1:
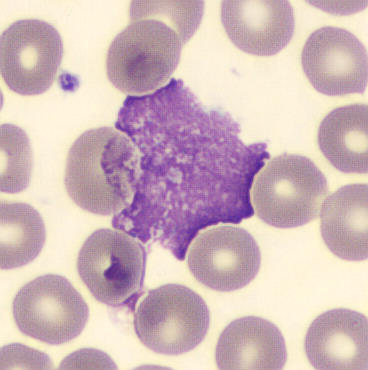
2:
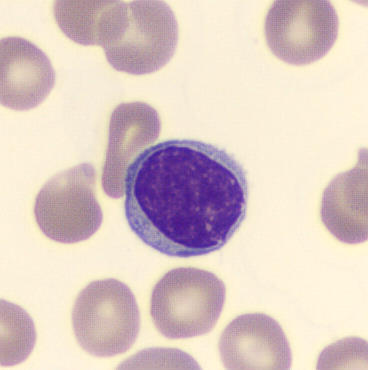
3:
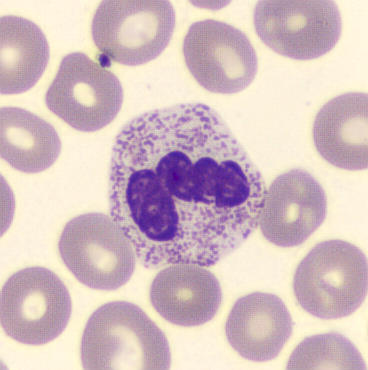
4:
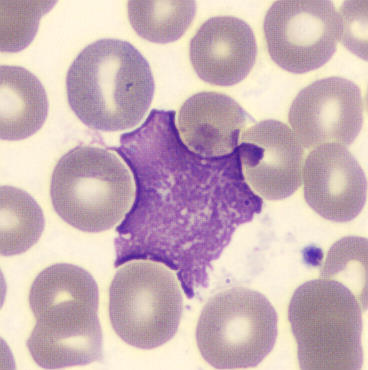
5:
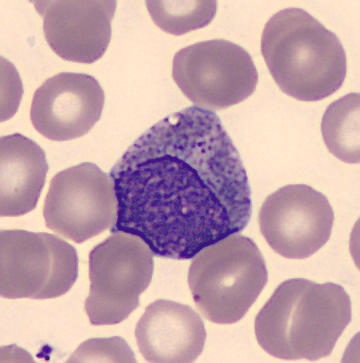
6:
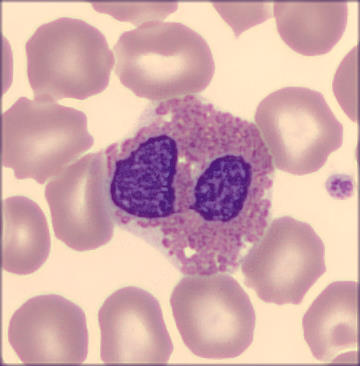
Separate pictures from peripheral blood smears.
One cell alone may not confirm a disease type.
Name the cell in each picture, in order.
1: lysed cell
2: marginal zone lymphoma cell
3: neutrophil
4: lysed cell
5: myelocyte
6: eosinophil